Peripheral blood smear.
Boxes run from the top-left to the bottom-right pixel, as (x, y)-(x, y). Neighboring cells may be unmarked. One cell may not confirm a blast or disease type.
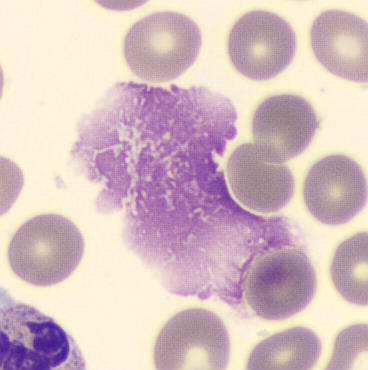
Lysed cell: (72, 80)-(238, 283)